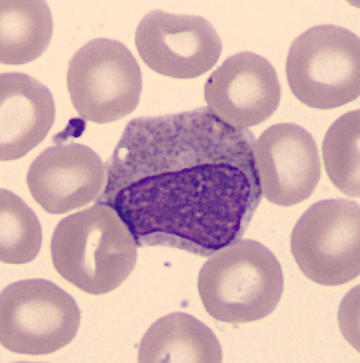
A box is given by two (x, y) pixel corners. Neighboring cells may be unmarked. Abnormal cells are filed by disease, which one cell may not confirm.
Peripheral blood smear.
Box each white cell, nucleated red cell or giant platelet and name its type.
Myelocyte: (99, 105)-(265, 256)